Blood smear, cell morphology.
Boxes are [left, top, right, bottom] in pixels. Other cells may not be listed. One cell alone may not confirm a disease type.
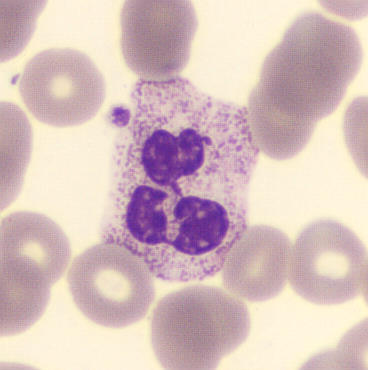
Neutrophil: [97, 70, 259, 286]